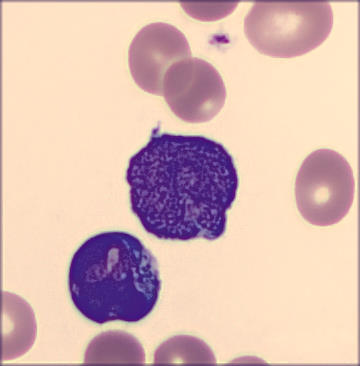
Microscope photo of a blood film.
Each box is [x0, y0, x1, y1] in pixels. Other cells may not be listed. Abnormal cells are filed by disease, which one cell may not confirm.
[66, 228, 161, 326]: lymphoblast
[124, 132, 239, 242]: lymphoblast